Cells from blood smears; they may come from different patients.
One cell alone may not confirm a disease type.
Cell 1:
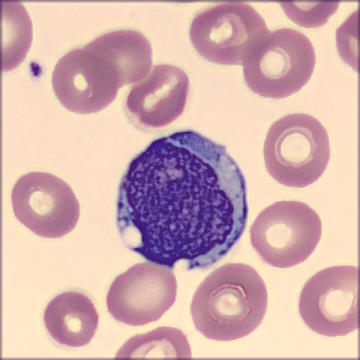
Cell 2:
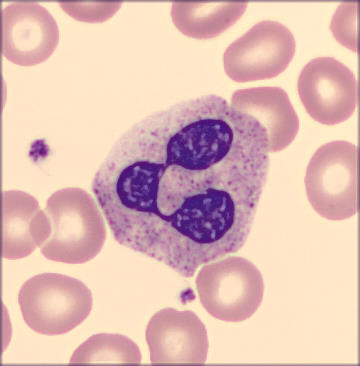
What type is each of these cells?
Cell 1: undifferentiated blast
Cell 2: neutrophil